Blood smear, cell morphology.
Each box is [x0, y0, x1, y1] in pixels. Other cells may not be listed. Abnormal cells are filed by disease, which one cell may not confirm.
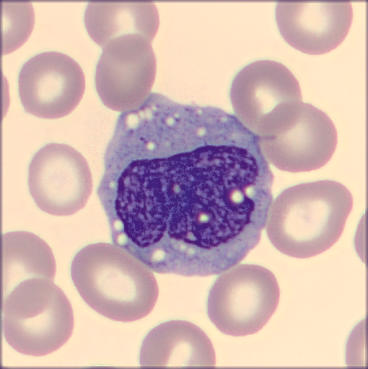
[93, 90, 276, 279]: monocyte